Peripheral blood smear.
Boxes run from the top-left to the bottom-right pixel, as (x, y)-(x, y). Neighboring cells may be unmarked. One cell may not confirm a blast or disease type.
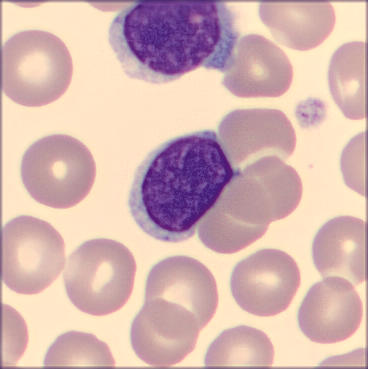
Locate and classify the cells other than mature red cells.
Chronic lymphocytic leukemia cell: (108, 0)-(237, 85)
Chronic lymphocytic leukemia cell: (127, 127)-(232, 242)